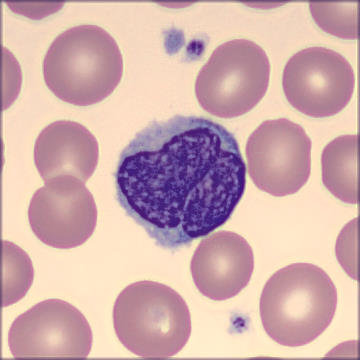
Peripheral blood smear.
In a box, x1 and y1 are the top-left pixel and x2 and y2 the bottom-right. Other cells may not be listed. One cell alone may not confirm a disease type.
Chronic lymphocytic leukemia cell: x1=113 y1=113 x2=248 y2=251